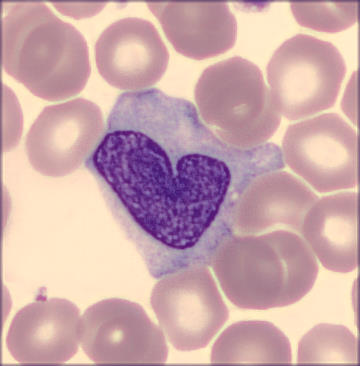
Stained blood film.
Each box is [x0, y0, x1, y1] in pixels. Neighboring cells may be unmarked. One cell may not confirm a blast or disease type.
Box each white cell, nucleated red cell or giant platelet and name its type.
Monocyte: [87, 86, 241, 279]